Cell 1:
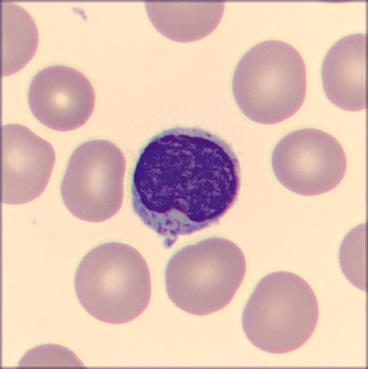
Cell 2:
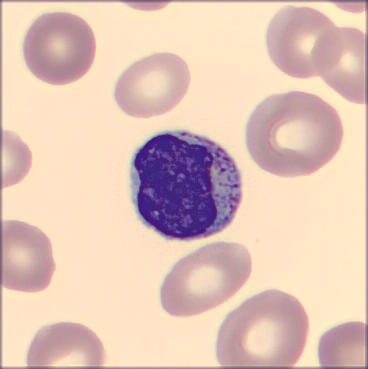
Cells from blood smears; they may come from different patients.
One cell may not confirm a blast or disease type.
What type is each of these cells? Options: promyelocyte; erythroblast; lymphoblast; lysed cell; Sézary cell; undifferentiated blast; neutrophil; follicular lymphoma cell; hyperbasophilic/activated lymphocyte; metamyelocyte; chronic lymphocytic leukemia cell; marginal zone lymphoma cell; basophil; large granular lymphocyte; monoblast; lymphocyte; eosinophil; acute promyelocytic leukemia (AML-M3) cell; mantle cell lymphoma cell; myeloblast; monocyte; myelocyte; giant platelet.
Cell 1: large granular lymphocyte
Cell 2: large granular lymphocyte